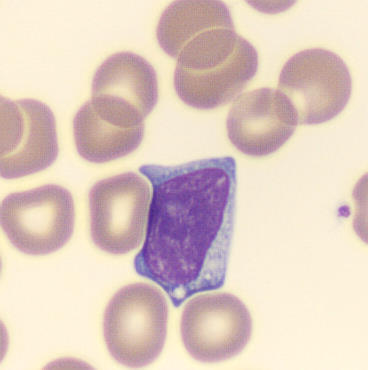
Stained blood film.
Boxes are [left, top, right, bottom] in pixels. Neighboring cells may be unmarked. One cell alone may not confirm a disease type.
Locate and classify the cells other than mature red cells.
Hyperbasophilic/activated lymphocyte: [132, 153, 241, 306]